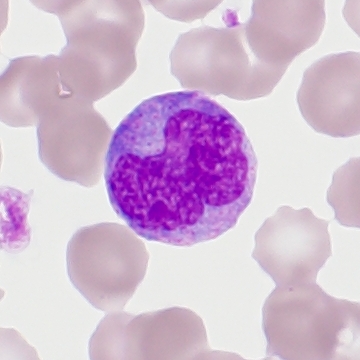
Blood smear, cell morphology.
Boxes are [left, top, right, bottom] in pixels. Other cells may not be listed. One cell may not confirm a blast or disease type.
Monocyte: [101, 88, 262, 250]